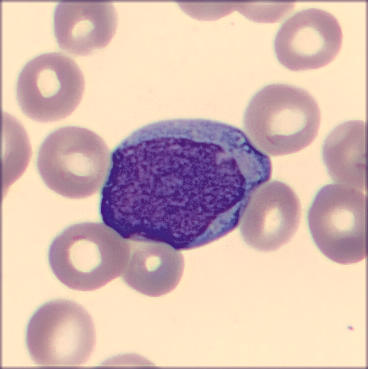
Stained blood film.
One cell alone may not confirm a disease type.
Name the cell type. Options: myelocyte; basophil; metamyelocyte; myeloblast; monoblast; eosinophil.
Myeloblast.